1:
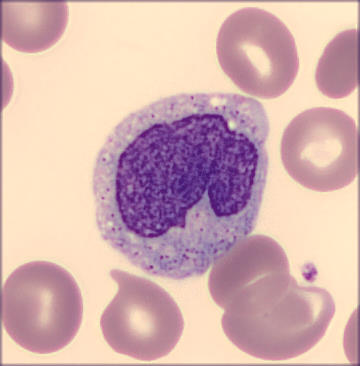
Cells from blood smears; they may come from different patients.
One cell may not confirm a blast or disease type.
Monocyte.
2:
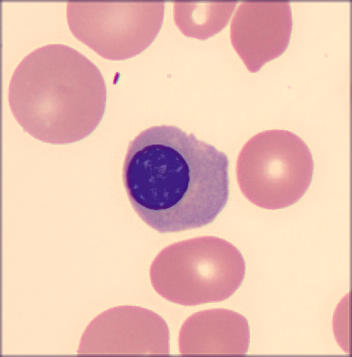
Erythroblast.
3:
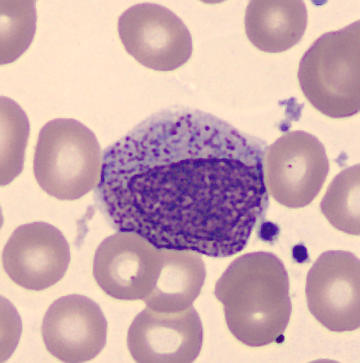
Promyelocyte.